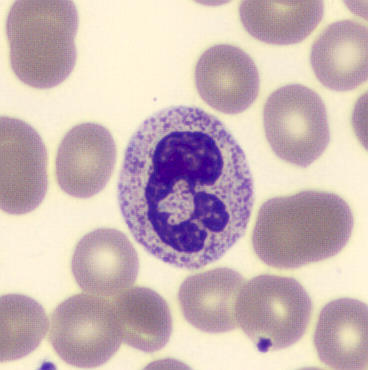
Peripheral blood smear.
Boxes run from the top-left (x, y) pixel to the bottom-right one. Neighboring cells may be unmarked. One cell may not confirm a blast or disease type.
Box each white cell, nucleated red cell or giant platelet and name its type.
Neutrophil: (114, 104) to (258, 271)